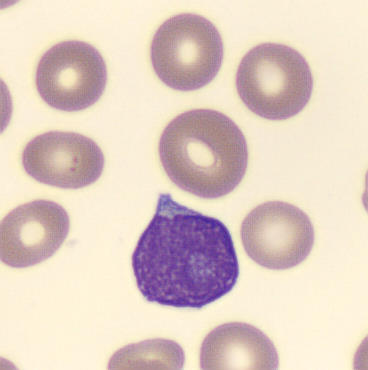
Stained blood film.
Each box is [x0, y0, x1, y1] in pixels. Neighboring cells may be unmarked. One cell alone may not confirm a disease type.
Undifferentiated blast: [130, 192, 241, 312]